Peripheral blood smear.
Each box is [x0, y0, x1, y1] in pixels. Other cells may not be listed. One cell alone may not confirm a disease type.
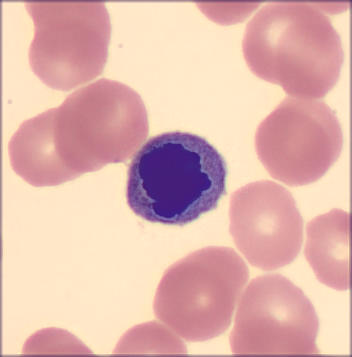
Erythroblast: [125, 129, 228, 227]